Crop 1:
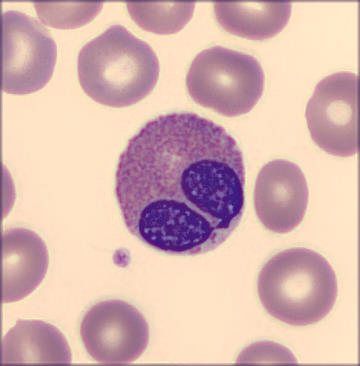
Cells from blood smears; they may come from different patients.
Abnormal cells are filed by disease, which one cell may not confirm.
Eosinophil.
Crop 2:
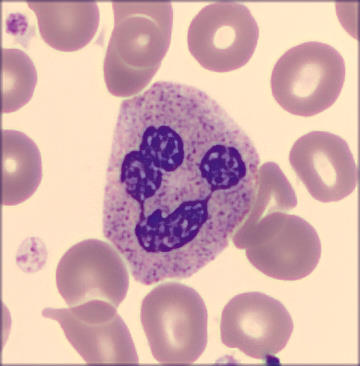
Neutrophil.
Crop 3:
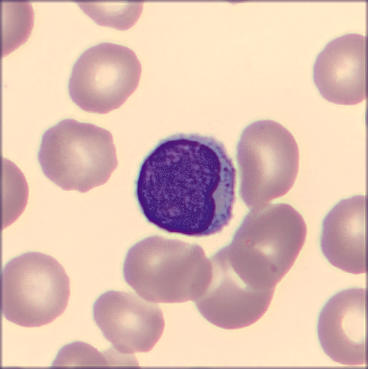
Lymphocyte.
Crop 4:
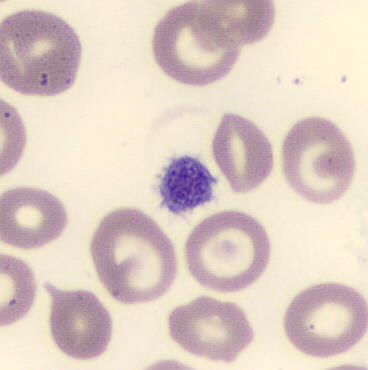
Giant platelet.